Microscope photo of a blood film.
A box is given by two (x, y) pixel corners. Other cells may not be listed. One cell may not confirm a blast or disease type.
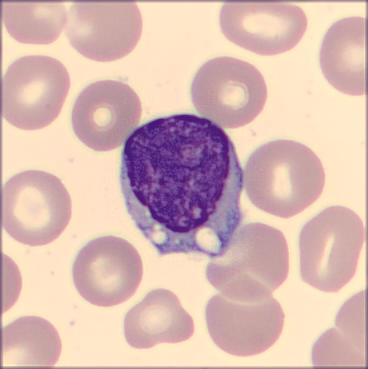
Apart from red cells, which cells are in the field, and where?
Chronic lymphocytic leukemia cell: (115, 111)-(244, 258)